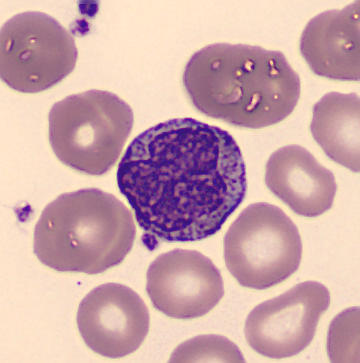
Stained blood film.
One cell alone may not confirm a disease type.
Classified as a myelocyte.